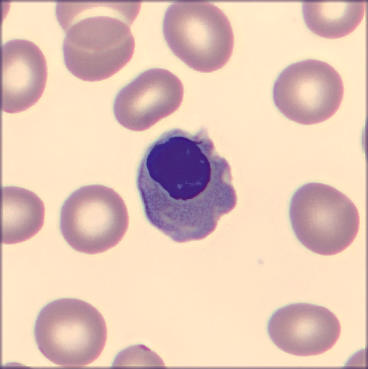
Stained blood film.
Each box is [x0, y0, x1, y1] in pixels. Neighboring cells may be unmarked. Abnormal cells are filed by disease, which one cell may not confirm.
[134, 125, 235, 243]: erythroblast